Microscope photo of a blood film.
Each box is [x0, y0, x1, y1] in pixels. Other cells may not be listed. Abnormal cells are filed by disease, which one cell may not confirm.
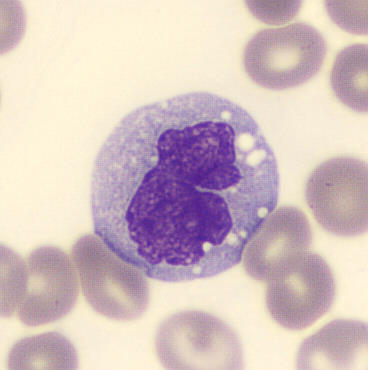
Monocyte: [87, 87, 277, 287]